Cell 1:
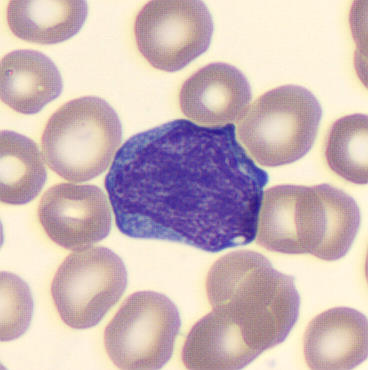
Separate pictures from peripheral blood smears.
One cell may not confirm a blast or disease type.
Mantle cell lymphoma cell.
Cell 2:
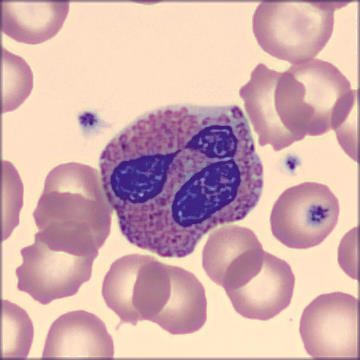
Eosinophil.
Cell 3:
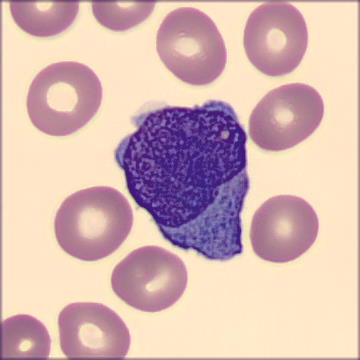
Acute promyelocytic leukemia (AML-M3) cell.